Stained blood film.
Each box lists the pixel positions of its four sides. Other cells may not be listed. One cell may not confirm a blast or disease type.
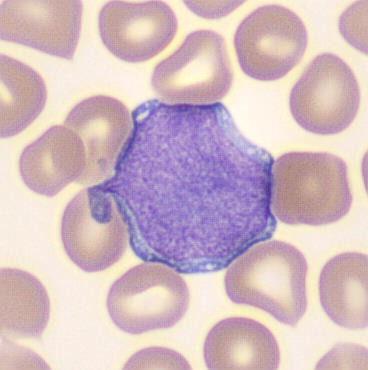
left=100, top=93, right=283, bottom=277: undifferentiated blast